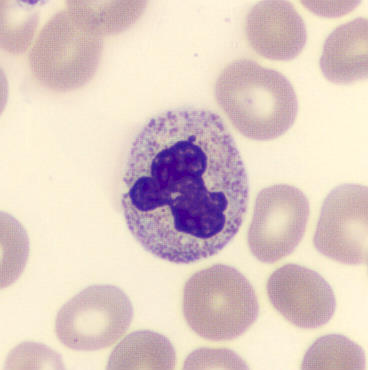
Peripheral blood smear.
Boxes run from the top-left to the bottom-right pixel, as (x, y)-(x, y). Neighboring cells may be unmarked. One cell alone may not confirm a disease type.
Neutrophil: (108, 104)-(252, 266)